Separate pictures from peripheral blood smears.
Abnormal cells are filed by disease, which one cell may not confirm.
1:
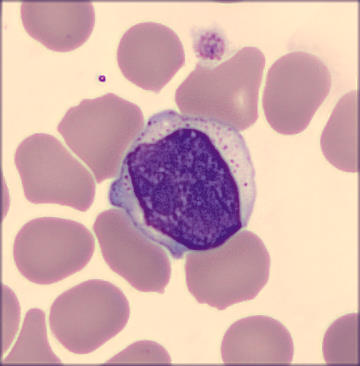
Large granular lymphocyte.
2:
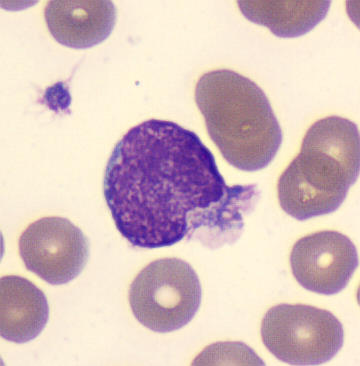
Mantle cell lymphoma cell.
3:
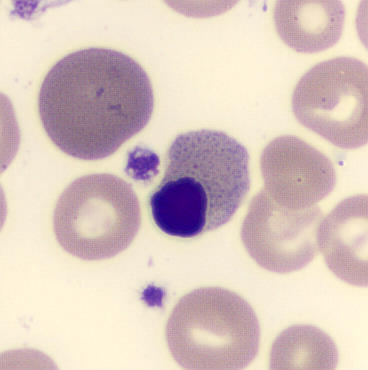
Erythroblast.